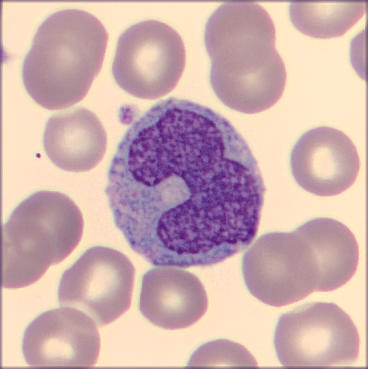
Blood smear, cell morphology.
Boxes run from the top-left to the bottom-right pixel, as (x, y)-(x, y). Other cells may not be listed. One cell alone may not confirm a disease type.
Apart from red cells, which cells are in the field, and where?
Monocyte: (104, 96)-(266, 269)